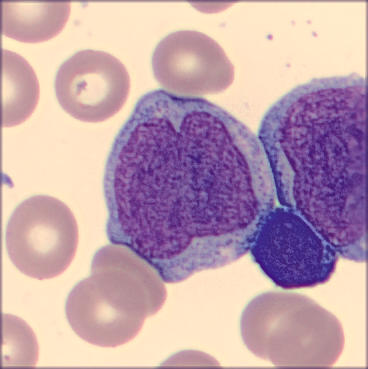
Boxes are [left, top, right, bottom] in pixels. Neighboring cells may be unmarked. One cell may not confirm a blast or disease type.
Microscope photo of a blood film.
Monoblast: [97, 87, 262, 285]
Monoblast: [260, 58, 368, 273]